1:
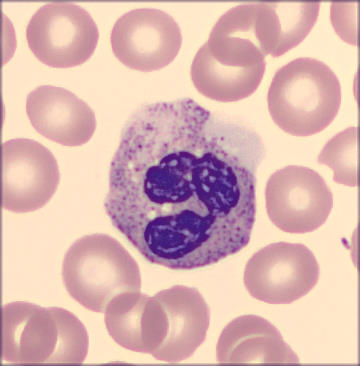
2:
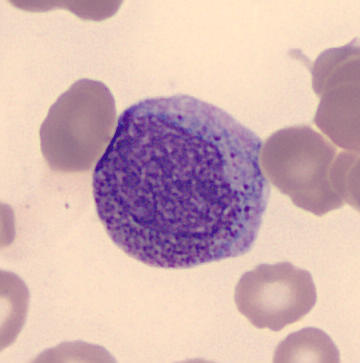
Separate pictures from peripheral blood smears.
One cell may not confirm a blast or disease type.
1: neutrophil
2: promyelocyte